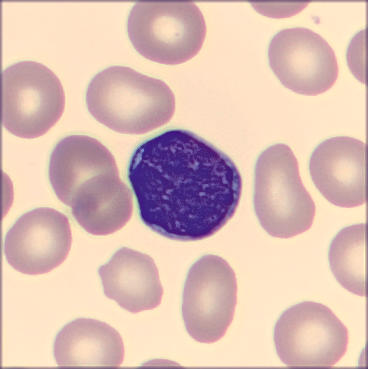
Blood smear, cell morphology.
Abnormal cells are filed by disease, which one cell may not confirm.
Classified as a chronic lymphocytic leukemia cell.